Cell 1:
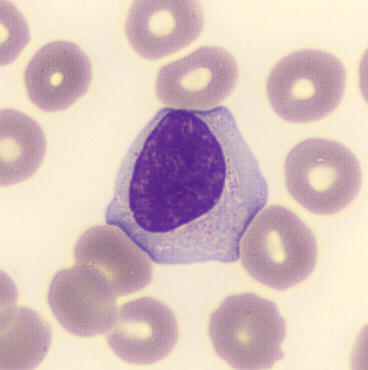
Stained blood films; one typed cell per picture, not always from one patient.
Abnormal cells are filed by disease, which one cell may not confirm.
Hyperbasophilic/activated lymphocyte.
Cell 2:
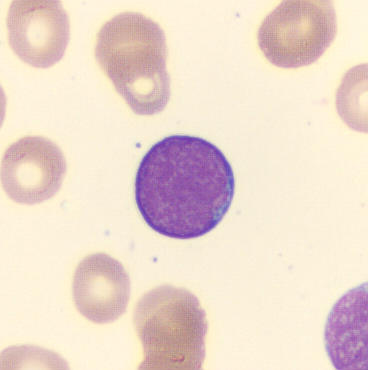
Lymphoblast.
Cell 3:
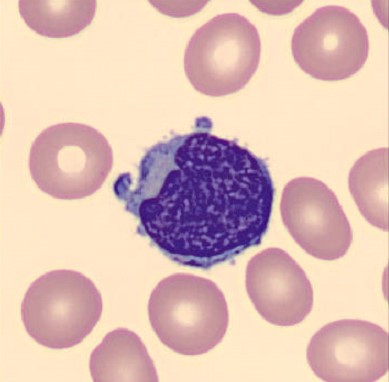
Mantle cell lymphoma cell.
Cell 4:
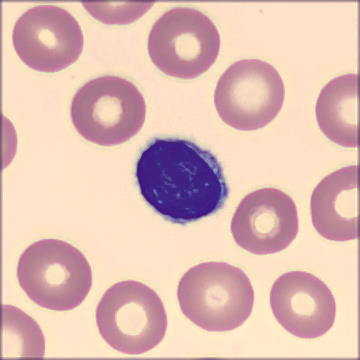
Chronic lymphocytic leukemia cell.
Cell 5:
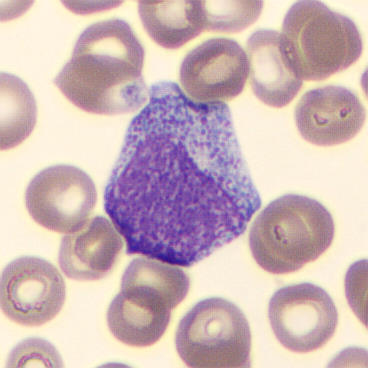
Promyelocyte.
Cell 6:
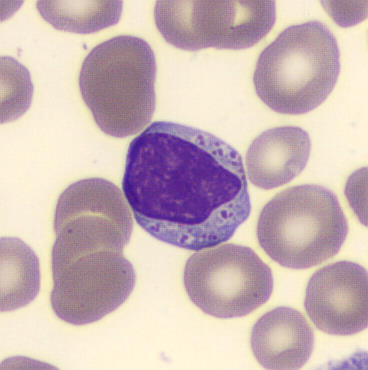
Large granular lymphocyte.